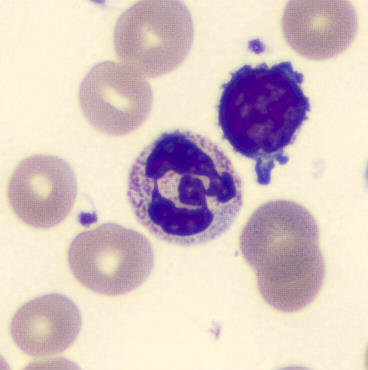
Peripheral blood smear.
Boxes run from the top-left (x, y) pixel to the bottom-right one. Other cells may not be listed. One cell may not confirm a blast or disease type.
Neutrophil: (124, 128) to (242, 250)
Lymphocyte: (197, 54) to (294, 170)